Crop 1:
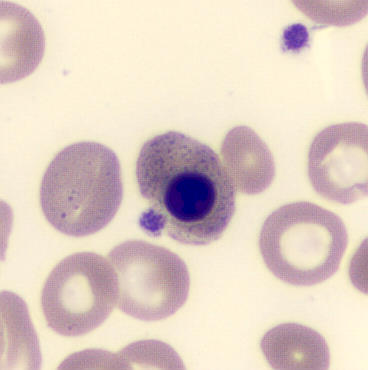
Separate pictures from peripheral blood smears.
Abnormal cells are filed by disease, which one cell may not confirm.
Erythroblast.
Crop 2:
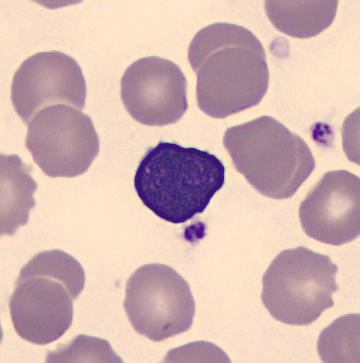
Sézary cell.
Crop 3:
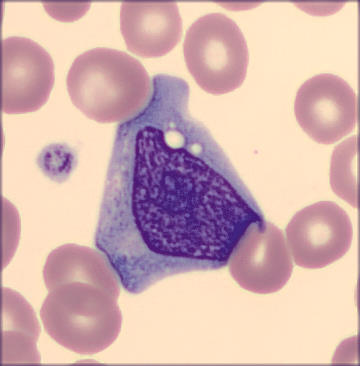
Hyperbasophilic/activated lymphocyte.
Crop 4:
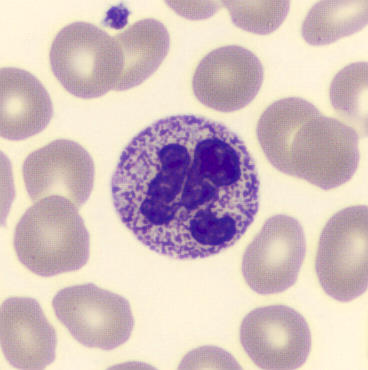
Neutrophil.
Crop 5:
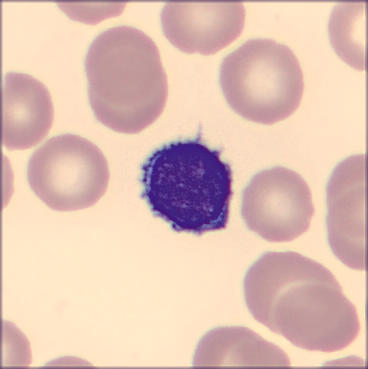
Chronic lymphocytic leukemia cell.
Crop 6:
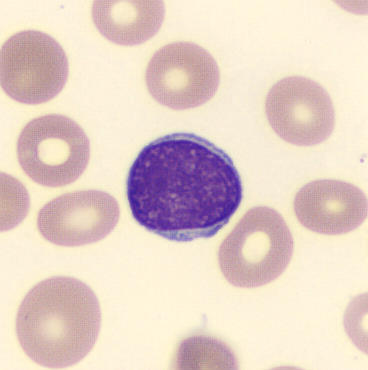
Mantle cell lymphoma cell.